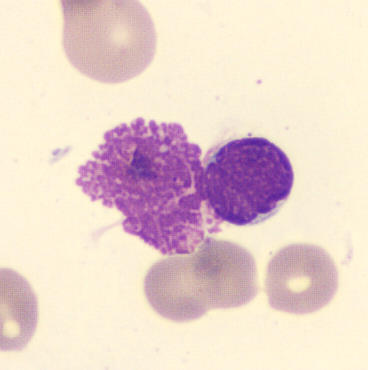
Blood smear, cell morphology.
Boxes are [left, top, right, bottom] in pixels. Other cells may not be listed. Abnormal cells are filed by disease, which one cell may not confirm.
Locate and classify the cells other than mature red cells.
Lysed cell: [77, 114, 206, 258]
Chronic lymphocytic leukemia cell: [202, 135, 272, 224]